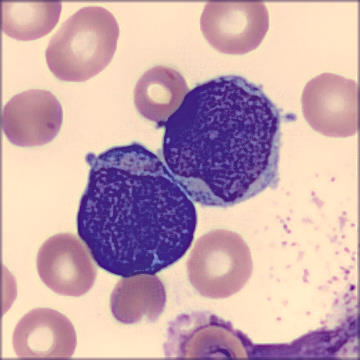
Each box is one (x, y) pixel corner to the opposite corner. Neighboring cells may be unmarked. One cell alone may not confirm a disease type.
Microscope photo of a blood film.
Acute promyelocytic leukemia (AML-M3) cell: (74, 139) to (198, 277)
Acute promyelocytic leukemia (AML-M3) cell: (160, 71) to (285, 208)